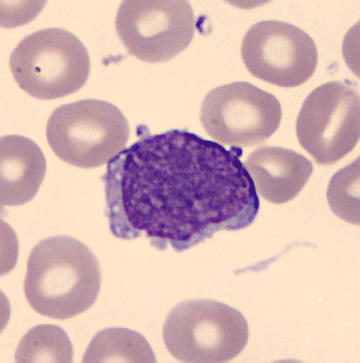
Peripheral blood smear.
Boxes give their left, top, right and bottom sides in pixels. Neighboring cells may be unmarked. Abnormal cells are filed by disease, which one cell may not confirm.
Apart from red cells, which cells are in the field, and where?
Lymphoblast: left=100, top=124, right=258, bottom=253